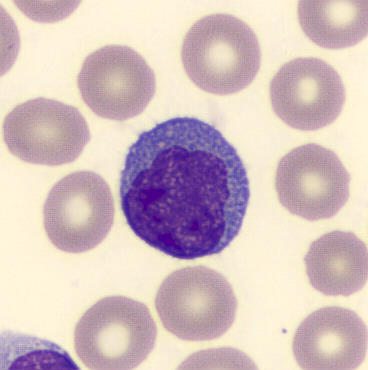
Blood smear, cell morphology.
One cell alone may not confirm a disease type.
The cell is a hyperbasophilic/activated lymphocyte.